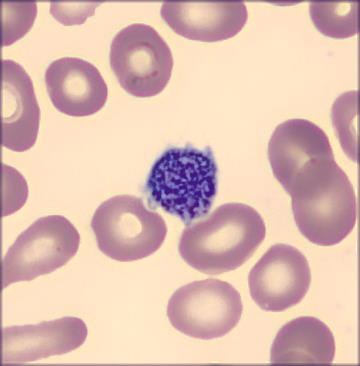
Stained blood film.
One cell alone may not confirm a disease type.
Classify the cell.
Giant platelet.